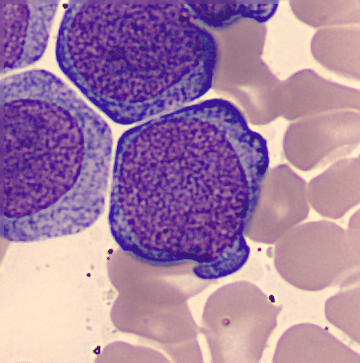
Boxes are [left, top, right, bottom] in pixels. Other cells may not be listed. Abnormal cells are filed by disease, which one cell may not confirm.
Blood smear, cell morphology.
Monoblast: [55, 0, 209, 87]
Monoblast: [99, 91, 260, 279]